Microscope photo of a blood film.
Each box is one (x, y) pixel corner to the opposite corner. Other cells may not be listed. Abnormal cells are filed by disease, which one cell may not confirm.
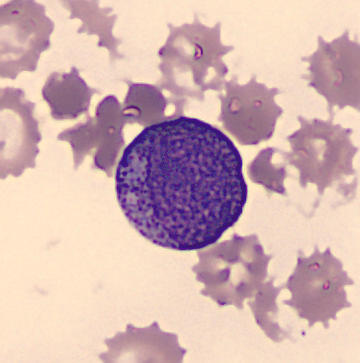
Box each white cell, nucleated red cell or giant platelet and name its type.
Promyelocyte: (112, 115) to (249, 253)